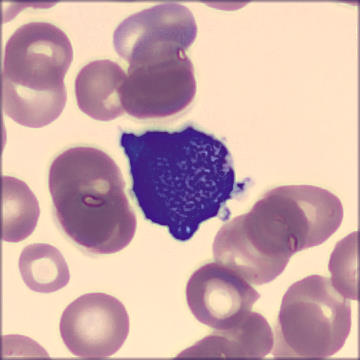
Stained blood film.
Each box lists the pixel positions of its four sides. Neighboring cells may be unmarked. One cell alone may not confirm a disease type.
left=123, top=124, right=236, bottom=240: lymphoblast